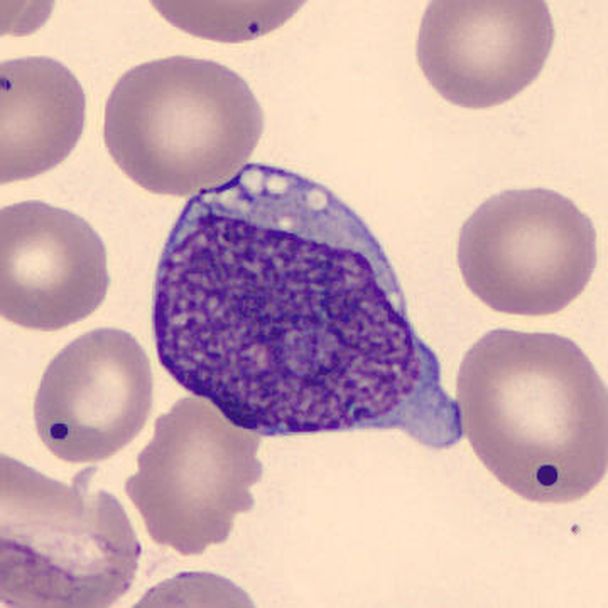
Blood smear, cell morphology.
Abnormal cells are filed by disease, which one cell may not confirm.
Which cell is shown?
This is a myeloblast.